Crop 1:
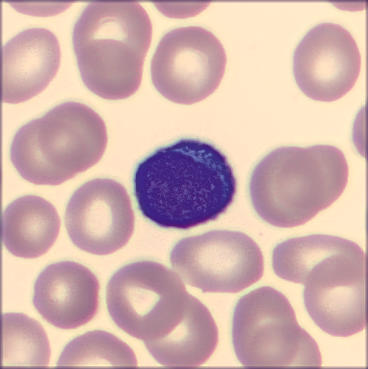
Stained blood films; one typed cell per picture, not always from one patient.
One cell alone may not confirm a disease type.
Lymphocyte.
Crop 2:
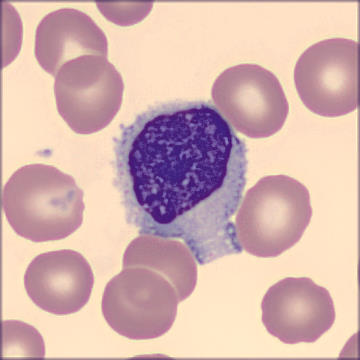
Large granular lymphocyte.
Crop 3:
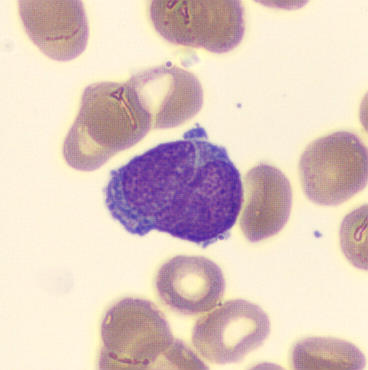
Acute promyelocytic leukemia (AML-M3) cell.
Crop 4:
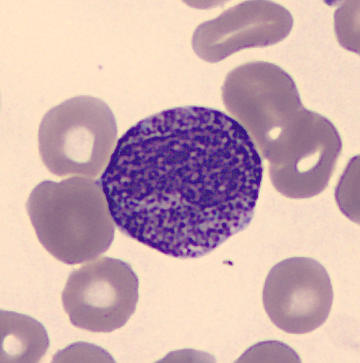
Promyelocyte.
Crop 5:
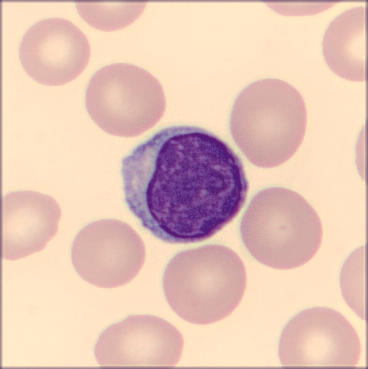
Lymphocyte.
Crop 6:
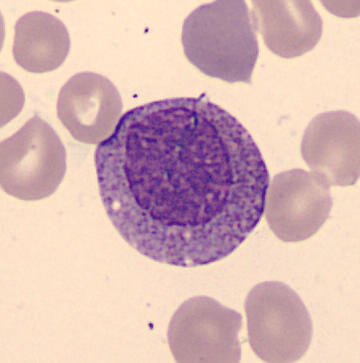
Myelocyte.